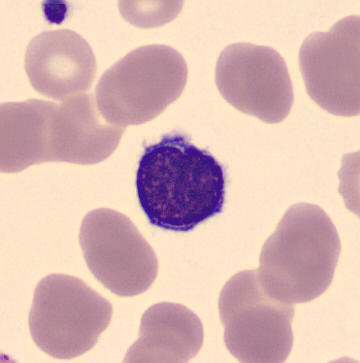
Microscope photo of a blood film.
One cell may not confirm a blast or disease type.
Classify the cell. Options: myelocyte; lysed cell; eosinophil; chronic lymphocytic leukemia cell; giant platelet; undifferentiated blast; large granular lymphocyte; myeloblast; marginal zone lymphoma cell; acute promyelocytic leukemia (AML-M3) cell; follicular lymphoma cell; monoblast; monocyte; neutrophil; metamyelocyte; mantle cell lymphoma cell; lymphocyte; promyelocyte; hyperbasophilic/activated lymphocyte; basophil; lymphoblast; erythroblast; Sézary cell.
Marginal zone lymphoma cell.